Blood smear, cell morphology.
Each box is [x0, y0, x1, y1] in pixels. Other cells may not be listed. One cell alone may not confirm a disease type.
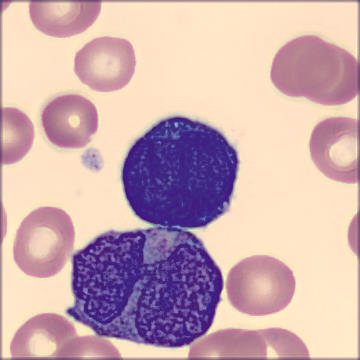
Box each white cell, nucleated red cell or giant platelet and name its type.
Acute promyelocytic leukemia (AML-M3) cell: [67, 223, 225, 351]
Acute promyelocytic leukemia (AML-M3) cell: [120, 112, 240, 231]